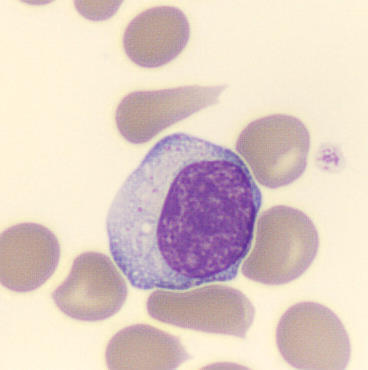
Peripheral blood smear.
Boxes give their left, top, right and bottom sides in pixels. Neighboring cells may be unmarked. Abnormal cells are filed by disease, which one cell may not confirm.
Large granular lymphocyte: left=102, top=132, right=263, bottom=292